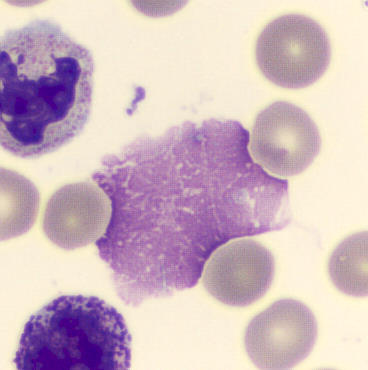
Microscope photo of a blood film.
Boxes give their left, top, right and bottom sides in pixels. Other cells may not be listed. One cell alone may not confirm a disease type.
Lysed cell: left=93, top=121, right=284, bottom=303